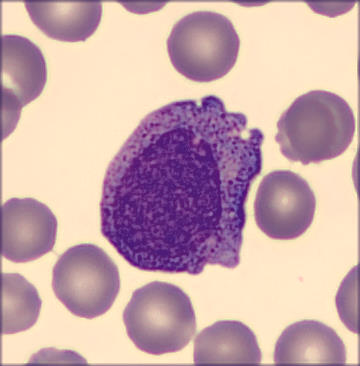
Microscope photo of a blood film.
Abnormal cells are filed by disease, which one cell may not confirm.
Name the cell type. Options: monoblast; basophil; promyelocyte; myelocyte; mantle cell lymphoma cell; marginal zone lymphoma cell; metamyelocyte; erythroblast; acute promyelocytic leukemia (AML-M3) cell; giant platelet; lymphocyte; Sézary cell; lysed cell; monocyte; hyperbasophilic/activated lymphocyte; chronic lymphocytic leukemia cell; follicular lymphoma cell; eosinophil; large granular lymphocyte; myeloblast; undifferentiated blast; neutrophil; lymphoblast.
This is a myelocyte.